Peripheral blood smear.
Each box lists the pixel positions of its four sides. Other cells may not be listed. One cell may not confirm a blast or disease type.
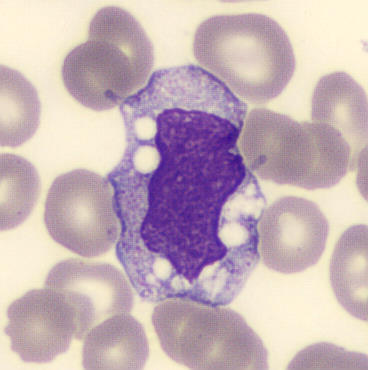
left=104, top=59, right=267, bottom=313: monocyte